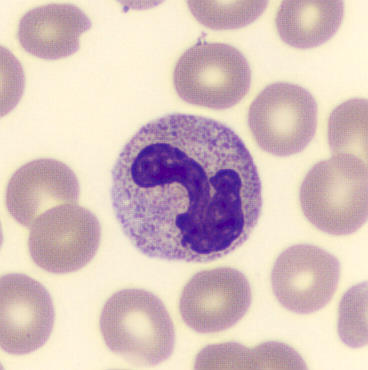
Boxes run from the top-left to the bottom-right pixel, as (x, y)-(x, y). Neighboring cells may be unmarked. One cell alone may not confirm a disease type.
Stained blood film.
Neutrophil: (108, 111)-(264, 265)